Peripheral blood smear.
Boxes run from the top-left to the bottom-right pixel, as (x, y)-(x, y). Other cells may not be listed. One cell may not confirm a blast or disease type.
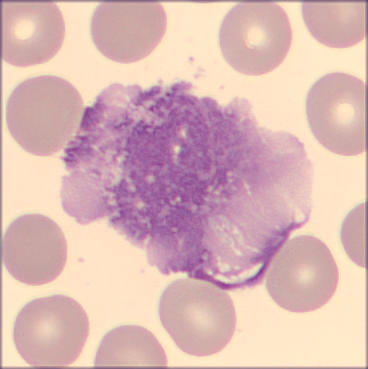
(61, 81)-(309, 289): lysed cell